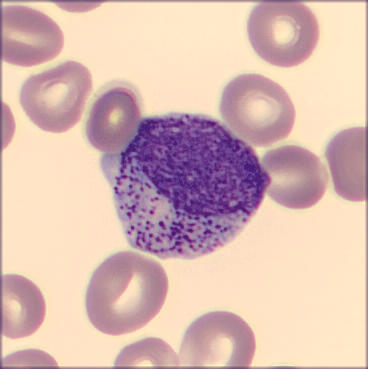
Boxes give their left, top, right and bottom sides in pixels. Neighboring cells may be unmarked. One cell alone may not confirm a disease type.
Microscope photo of a blood film.
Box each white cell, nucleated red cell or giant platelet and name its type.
Myelocyte: left=102, top=110, right=269, bottom=260